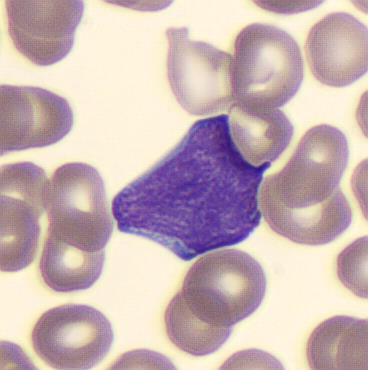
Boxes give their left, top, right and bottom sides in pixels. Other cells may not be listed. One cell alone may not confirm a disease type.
Microscope photo of a blood film.
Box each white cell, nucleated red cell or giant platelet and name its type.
Myeloblast: left=110, top=115, right=268, bottom=262